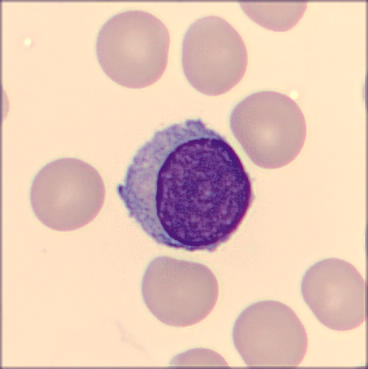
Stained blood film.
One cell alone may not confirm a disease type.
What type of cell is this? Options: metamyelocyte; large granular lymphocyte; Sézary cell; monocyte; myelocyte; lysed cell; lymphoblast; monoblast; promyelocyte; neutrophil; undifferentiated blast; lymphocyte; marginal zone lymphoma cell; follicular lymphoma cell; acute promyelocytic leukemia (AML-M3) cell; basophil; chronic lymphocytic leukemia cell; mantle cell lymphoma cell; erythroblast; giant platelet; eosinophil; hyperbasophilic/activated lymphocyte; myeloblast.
The cell is a lymphocyte.